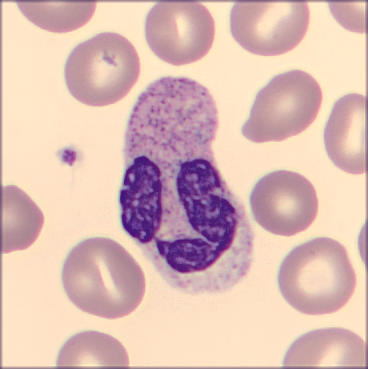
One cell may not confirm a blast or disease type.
Peripheral blood smear.
Neutrophil.